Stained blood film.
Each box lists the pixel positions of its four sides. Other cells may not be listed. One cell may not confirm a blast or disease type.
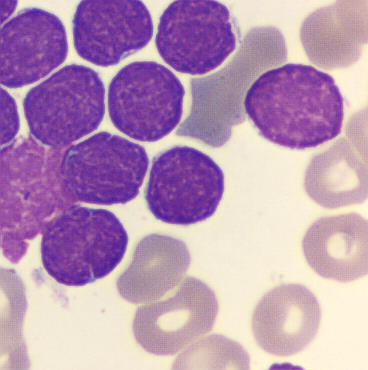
8 cells are marked: follicular lymphoma cell (8).
Follicular lymphoma cell: left=23, top=72, right=100, bottom=139
Follicular lymphoma cell: left=30, top=210, right=132, bottom=299
Follicular lymphoma cell: left=57, top=130, right=148, bottom=207
Follicular lymphoma cell: left=71, top=0, right=144, bottom=58
Follicular lymphoma cell: left=105, top=60, right=190, bottom=125
Follicular lymphoma cell: left=148, top=134, right=238, bottom=224
Follicular lymphoma cell: left=156, top=0, right=231, bottom=63
Follicular lymphoma cell: left=245, top=61, right=347, bottom=150